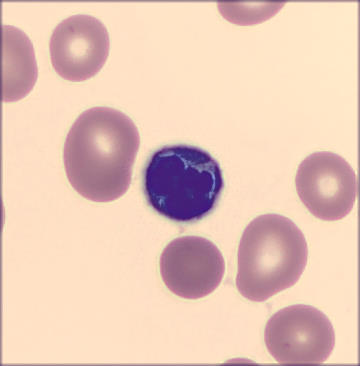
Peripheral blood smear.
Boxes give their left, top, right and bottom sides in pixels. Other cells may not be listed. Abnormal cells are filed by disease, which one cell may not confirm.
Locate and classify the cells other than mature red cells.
Erythroblast: left=139, top=141, right=225, bottom=222